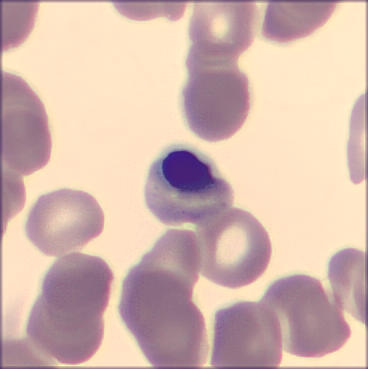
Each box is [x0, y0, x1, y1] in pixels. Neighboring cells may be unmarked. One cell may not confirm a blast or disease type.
Blood smear, cell morphology.
Erythroblast: [140, 143, 232, 224]